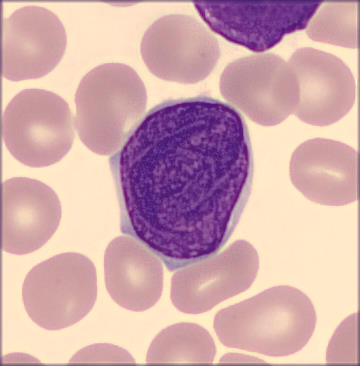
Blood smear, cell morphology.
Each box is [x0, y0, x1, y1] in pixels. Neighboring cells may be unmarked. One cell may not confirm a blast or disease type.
[111, 96, 254, 267]: Sézary cell